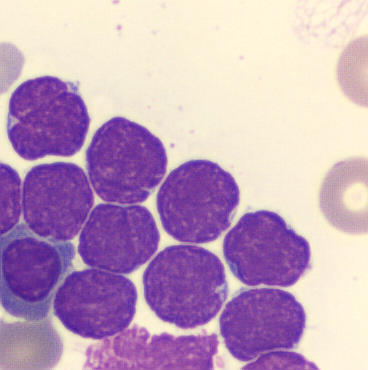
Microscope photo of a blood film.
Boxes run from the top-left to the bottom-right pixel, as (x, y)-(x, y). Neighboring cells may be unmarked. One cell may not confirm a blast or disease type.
10 cells are marked: follicular lymphoma cell (9) and erythroblast (1).
(0, 241)-(52, 308): erythroblast
(2, 73)-(91, 161): follicular lymphoma cell
(21, 159)-(93, 238): follicular lymphoma cell
(67, 277)-(140, 335): follicular lymphoma cell
(75, 200)-(161, 274): follicular lymphoma cell
(85, 114)-(166, 204): follicular lymphoma cell
(142, 245)-(226, 327): follicular lymphoma cell
(155, 157)-(240, 243): follicular lymphoma cell
(220, 208)-(313, 288): follicular lymphoma cell
(220, 284)-(307, 366): follicular lymphoma cell